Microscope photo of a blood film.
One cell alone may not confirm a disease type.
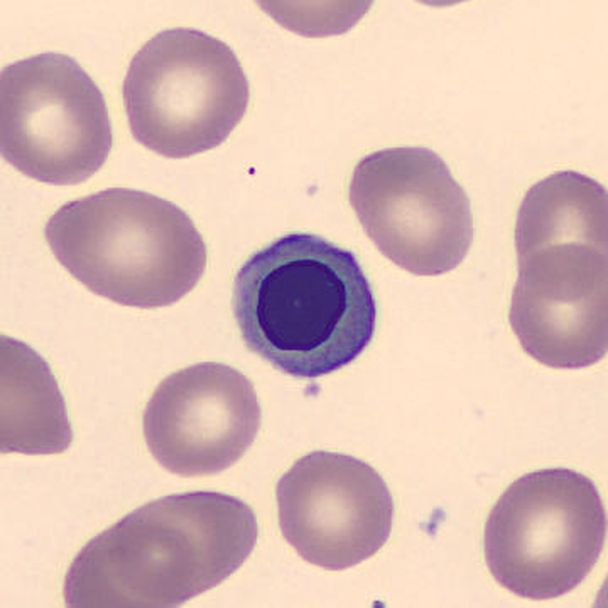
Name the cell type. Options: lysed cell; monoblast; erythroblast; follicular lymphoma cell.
The cell is an erythroblast.